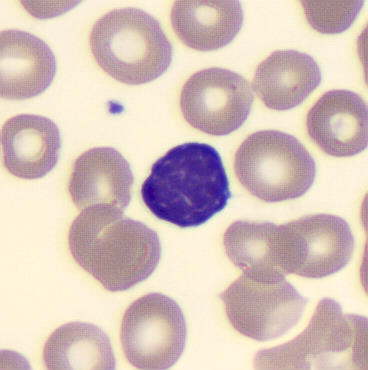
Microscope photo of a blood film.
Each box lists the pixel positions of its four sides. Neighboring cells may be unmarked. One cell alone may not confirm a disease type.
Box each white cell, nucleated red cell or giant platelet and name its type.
Chronic lymphocytic leukemia cell: left=138, top=138, right=234, bottom=229